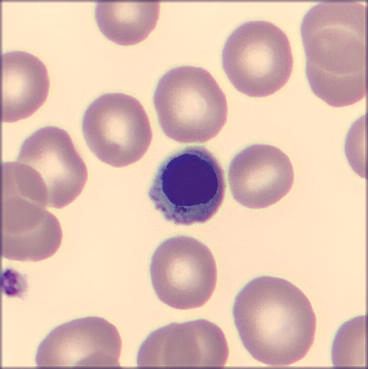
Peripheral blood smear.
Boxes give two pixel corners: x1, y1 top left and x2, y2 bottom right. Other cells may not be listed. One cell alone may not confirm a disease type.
x1=147 y1=145 x2=226 y2=225: erythroblast